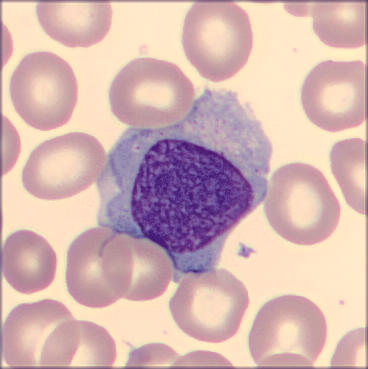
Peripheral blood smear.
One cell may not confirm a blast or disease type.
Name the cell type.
This is a hyperbasophilic/activated lymphocyte.